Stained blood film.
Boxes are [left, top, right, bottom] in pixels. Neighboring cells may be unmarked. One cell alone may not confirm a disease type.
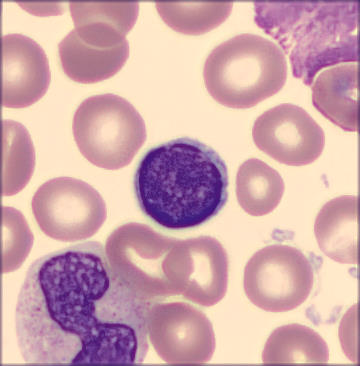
Monocyte: [20, 249, 136, 366]
Chronic lymphocytic leukemia cell: [134, 135, 229, 229]